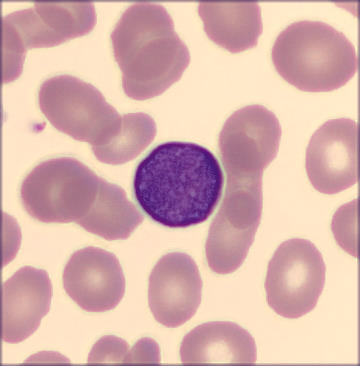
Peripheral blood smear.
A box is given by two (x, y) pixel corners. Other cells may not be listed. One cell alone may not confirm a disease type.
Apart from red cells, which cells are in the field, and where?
Lymphoblast: (131, 139)-(223, 228)